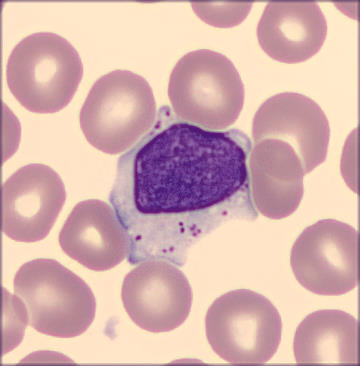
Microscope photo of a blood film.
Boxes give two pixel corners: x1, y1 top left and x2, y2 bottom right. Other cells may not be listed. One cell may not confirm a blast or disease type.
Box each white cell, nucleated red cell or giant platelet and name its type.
Large granular lymphocyte: x1=109 y1=119 x2=254 y2=271